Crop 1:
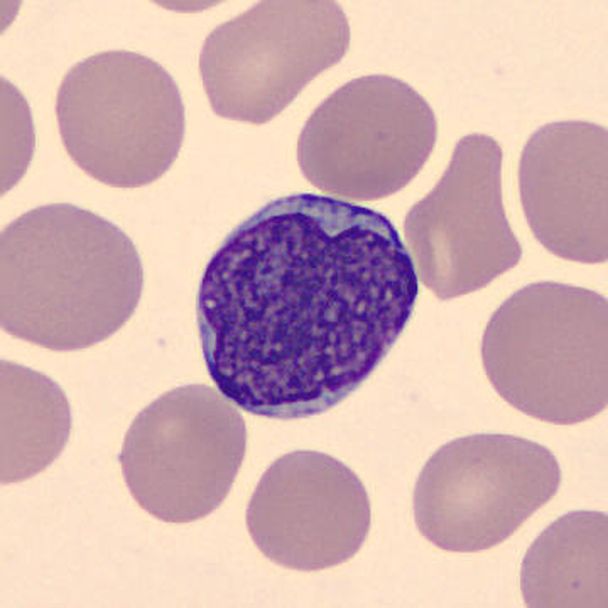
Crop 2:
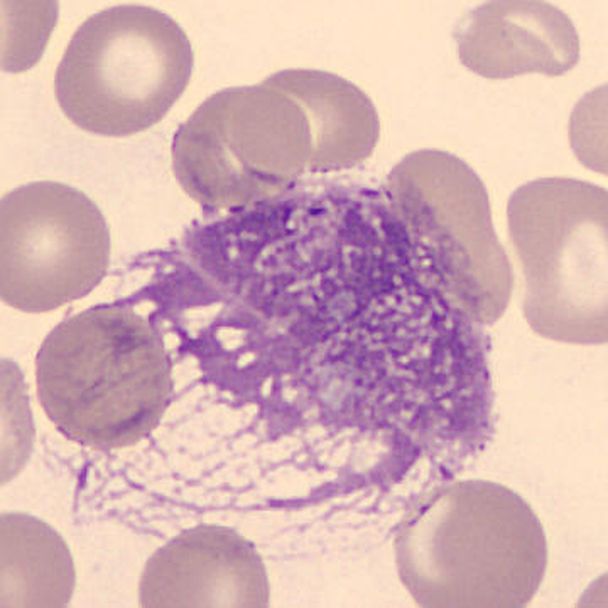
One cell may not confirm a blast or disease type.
Cells from blood smears; they may come from different patients.
Crop 1: lymphocyte
Crop 2: lysed cell